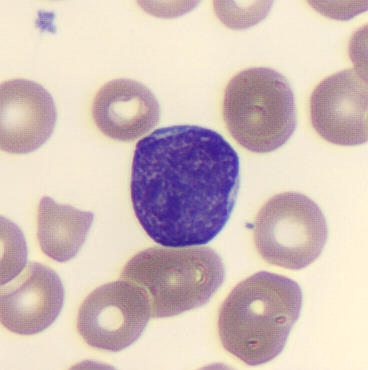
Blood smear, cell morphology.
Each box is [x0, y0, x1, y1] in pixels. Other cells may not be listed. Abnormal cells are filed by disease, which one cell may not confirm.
Lymphoblast: [127, 121, 243, 249]